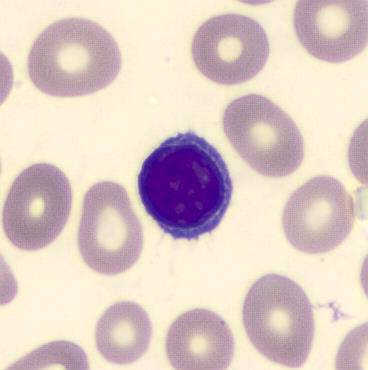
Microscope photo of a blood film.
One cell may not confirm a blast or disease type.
Cell type: lymphocyte.